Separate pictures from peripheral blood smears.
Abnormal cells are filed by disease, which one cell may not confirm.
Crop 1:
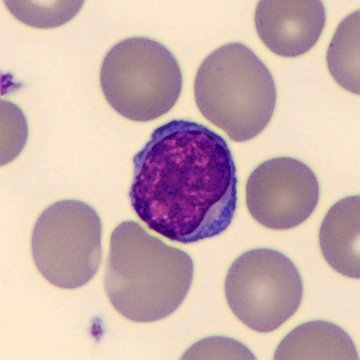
Lymphocyte.
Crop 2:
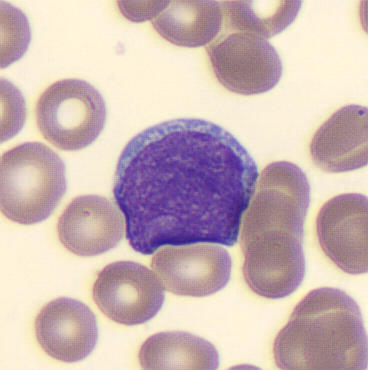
Myeloblast.
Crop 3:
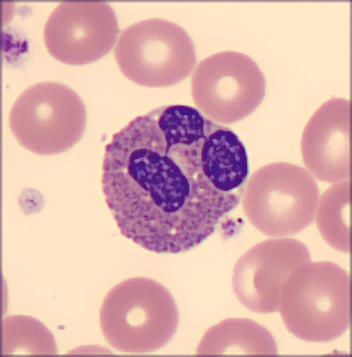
Eosinophil.
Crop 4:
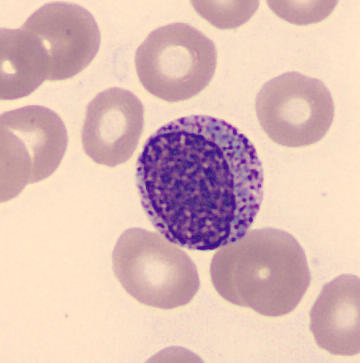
Myelocyte.